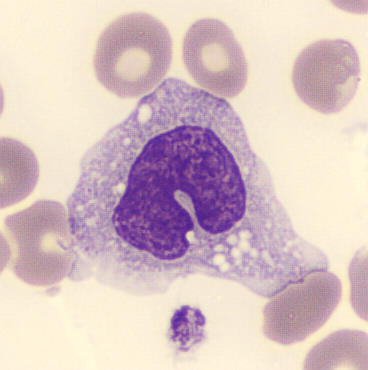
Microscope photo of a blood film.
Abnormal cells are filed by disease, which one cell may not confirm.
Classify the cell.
This is a monocyte.